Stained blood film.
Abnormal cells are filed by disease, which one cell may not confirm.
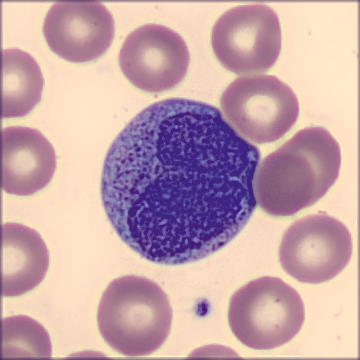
The cell is an acute promyelocytic leukemia (AML-M3) cell.